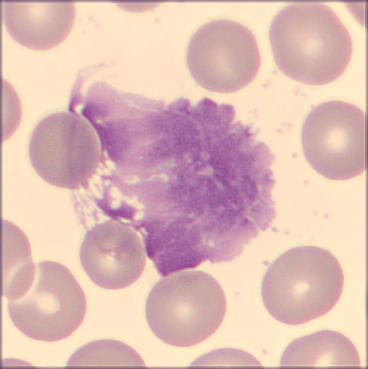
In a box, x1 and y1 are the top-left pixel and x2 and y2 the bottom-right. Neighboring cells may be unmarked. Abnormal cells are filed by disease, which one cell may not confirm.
Stained blood film.
x1=83 y1=97 x2=276 y2=277: lysed cell